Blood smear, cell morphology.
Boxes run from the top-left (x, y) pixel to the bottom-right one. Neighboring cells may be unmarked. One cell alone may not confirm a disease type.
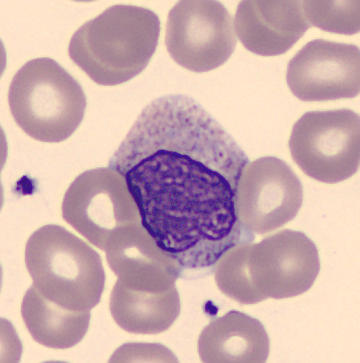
Myelocyte: (106, 96) to (251, 276)